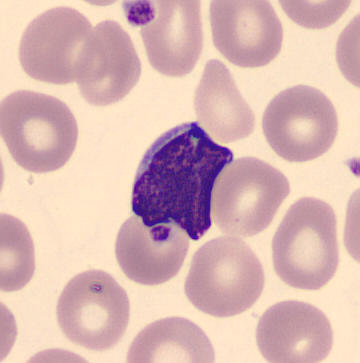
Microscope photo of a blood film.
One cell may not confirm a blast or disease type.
This is a chronic lymphocytic leukemia cell.